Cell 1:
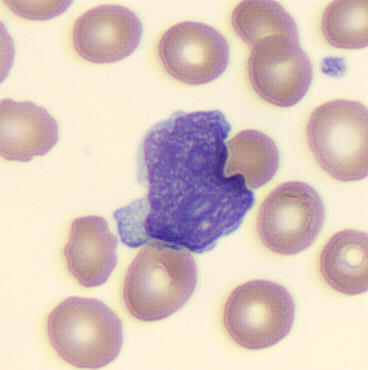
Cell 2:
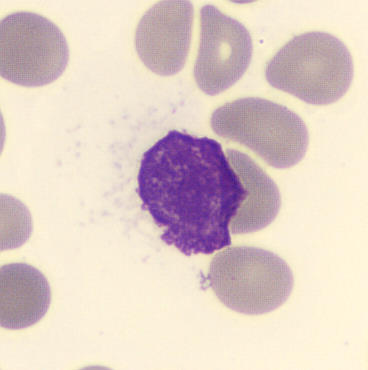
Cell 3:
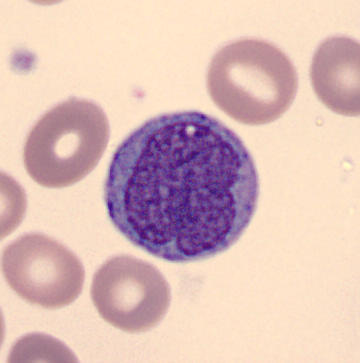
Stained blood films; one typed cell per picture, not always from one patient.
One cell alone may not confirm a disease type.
Cell 1: lymphoblast
Cell 2: lysed cell
Cell 3: monoblast